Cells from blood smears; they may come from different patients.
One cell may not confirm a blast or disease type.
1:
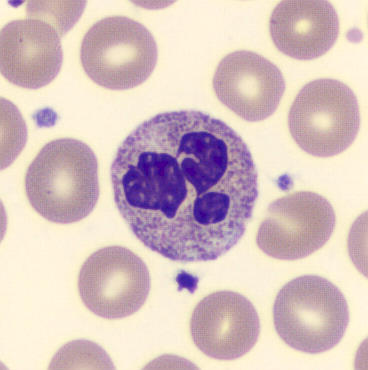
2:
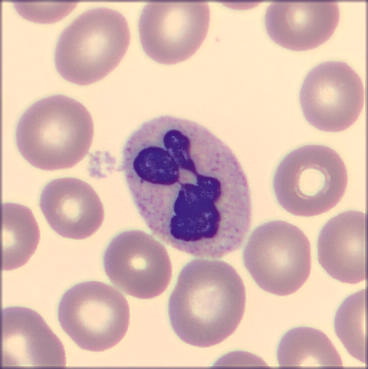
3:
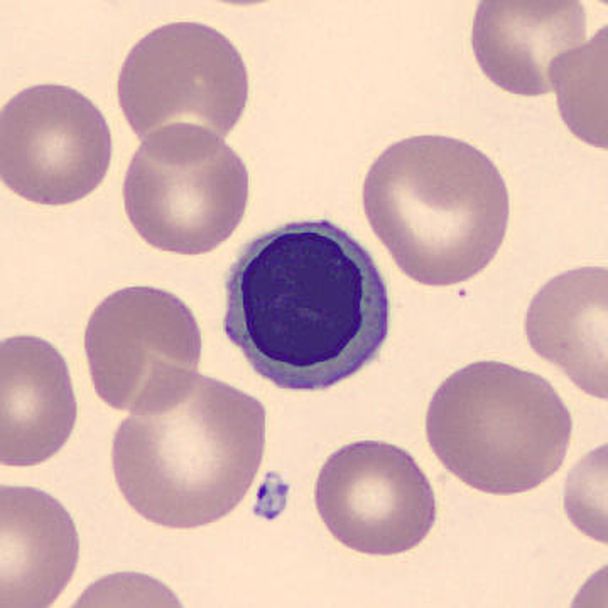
1: neutrophil
2: neutrophil
3: erythroblast